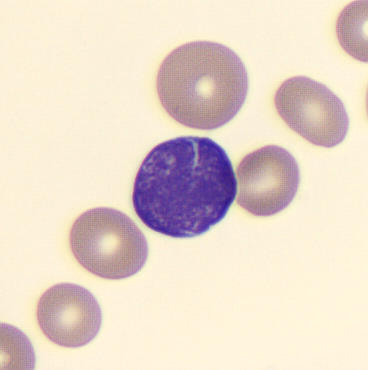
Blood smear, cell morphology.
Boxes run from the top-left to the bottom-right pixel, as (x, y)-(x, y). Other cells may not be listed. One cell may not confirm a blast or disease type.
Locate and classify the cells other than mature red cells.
Mantle cell lymphoma cell: (129, 133)-(238, 240)